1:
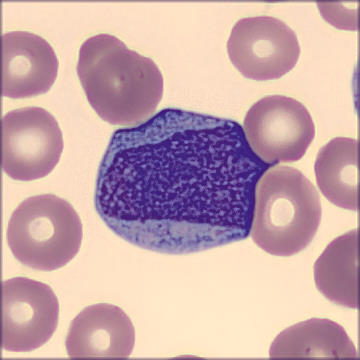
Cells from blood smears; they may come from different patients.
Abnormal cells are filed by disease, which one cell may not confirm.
Myeloblast.
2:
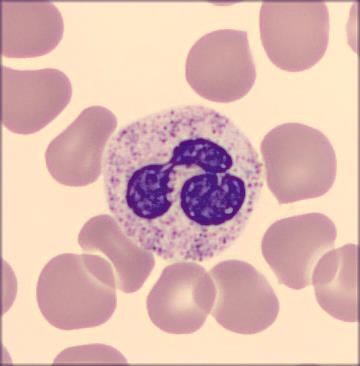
Neutrophil.
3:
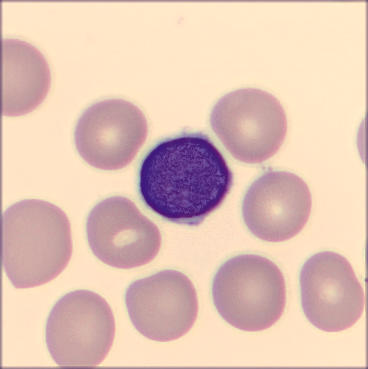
Follicular lymphoma cell.
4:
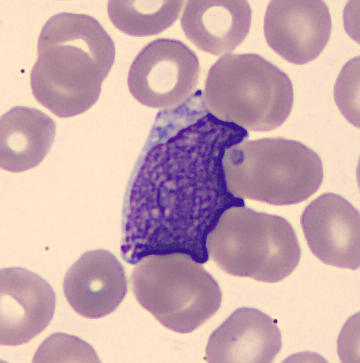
Myeloblast.
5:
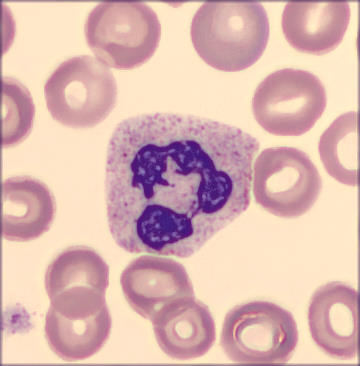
Neutrophil.
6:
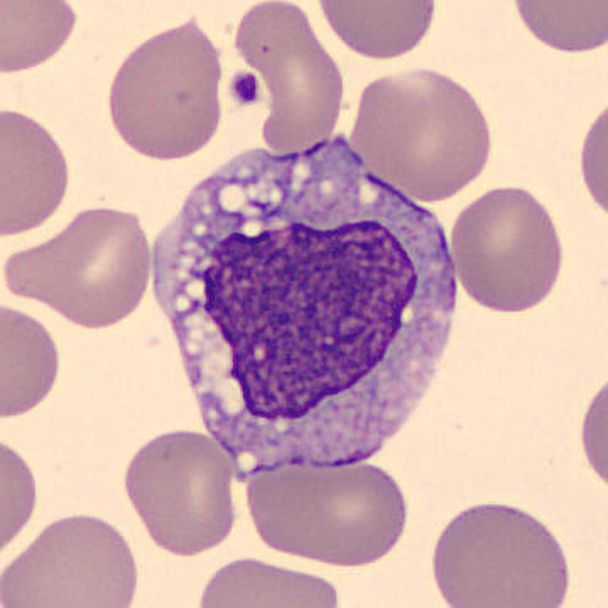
Monocyte.